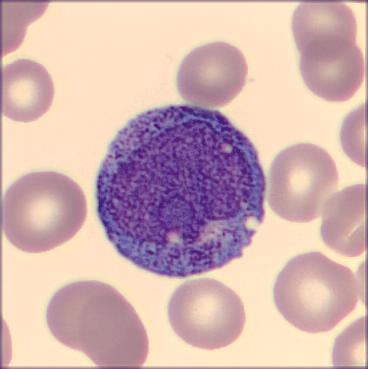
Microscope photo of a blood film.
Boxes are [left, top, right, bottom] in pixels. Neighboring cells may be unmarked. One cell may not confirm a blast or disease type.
Myeloblast: [90, 101, 267, 278]